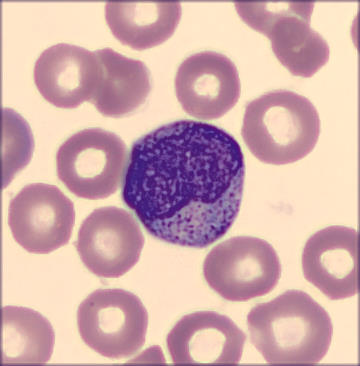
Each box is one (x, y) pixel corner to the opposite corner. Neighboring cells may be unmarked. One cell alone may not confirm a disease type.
Microscope photo of a blood film.
Metamyelocyte: (120, 117) to (247, 250)